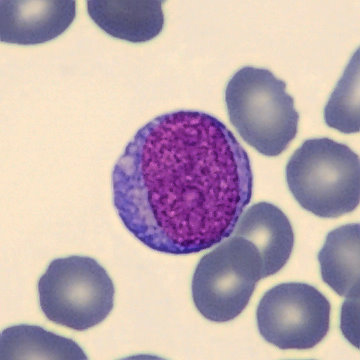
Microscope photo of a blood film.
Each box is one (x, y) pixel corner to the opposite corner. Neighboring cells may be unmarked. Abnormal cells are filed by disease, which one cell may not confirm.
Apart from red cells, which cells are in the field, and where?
Myeloblast: (89, 349) to (194, 359)
Myeloblast: (108, 107) to (254, 256)